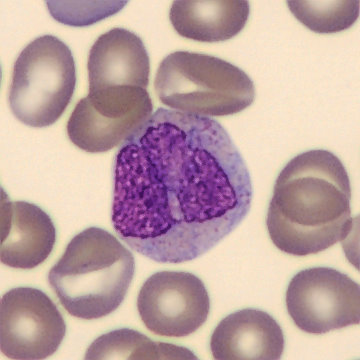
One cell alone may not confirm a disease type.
Peripheral blood smear.
The cell is a monocyte.